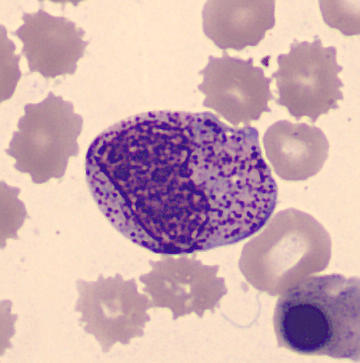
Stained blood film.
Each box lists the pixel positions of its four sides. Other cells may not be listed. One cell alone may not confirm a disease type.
Myelocyte: left=83, top=103, right=274, bottom=257
Erythroblast: left=236, top=260, right=347, bottom=363